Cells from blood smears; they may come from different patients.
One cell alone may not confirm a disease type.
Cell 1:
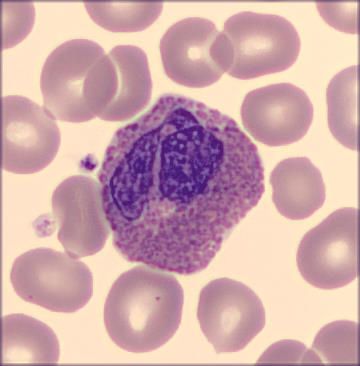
Eosinophil.
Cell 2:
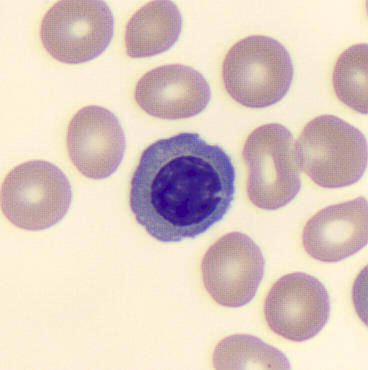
Erythroblast.